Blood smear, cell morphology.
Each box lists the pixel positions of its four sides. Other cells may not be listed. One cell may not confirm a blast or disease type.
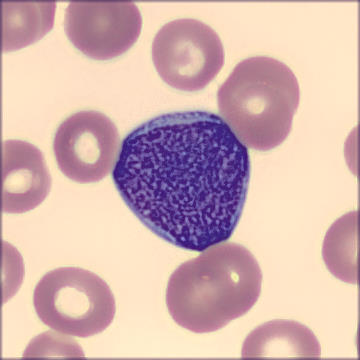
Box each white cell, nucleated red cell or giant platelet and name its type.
Myeloblast: left=112, top=106, right=252, bottom=252